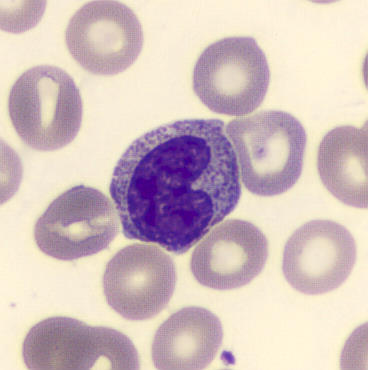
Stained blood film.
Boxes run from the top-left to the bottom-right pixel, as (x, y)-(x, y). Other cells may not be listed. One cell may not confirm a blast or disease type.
(107, 115)-(243, 255): metamyelocyte